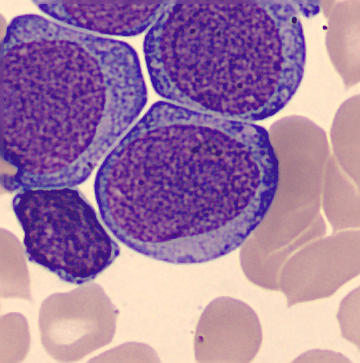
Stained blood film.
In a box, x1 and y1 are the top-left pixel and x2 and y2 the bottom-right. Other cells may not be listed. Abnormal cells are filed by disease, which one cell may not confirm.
Monoblast: x1=91 y1=97 x2=278 y2=266